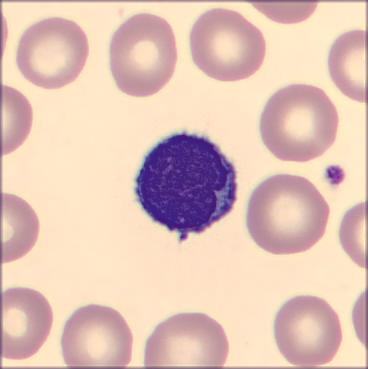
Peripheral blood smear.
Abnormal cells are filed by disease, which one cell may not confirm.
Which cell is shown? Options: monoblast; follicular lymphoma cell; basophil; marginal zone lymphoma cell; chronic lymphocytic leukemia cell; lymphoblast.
Chronic lymphocytic leukemia cell.